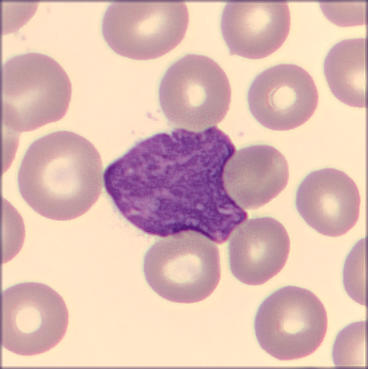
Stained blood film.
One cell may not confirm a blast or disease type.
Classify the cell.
The cell is a lysed cell.